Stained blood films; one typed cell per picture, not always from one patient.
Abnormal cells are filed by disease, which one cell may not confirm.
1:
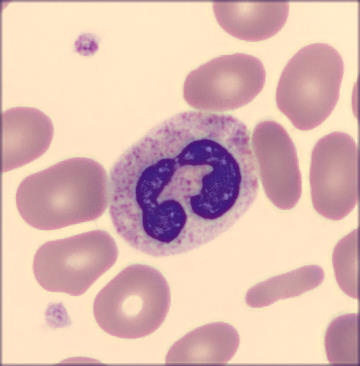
Neutrophil.
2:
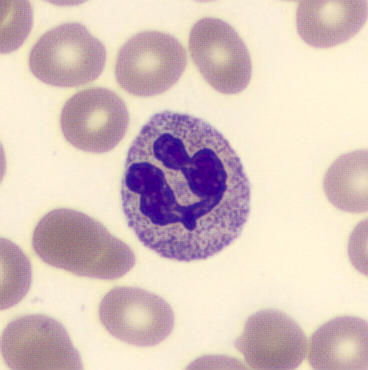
Neutrophil.
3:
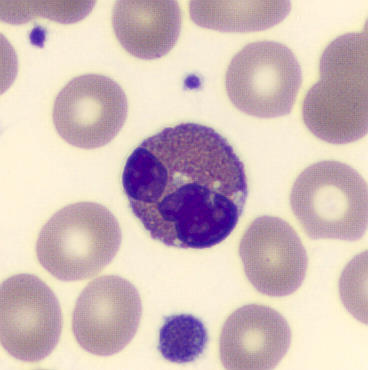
Eosinophil.
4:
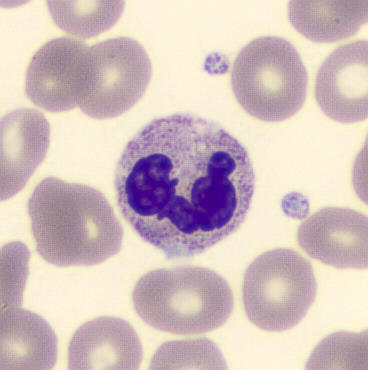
Neutrophil.
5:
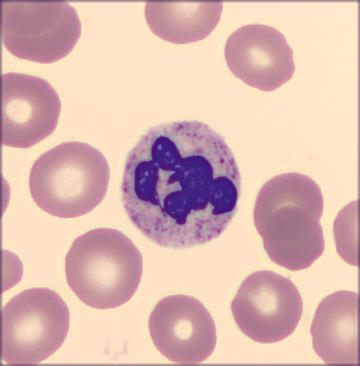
Neutrophil.
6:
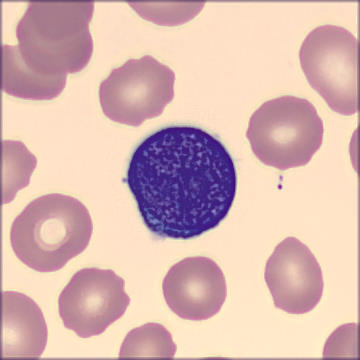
Lymphoblast.